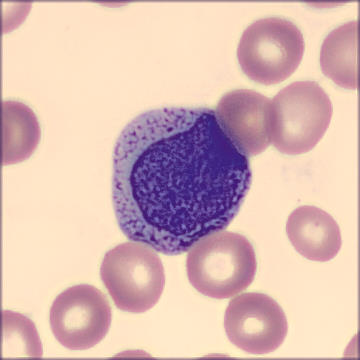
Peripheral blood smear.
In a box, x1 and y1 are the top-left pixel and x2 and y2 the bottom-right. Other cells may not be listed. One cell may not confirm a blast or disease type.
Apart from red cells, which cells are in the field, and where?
Acute promyelocytic leukemia (AML-M3) cell: x1=110 y1=105 x2=252 y2=255